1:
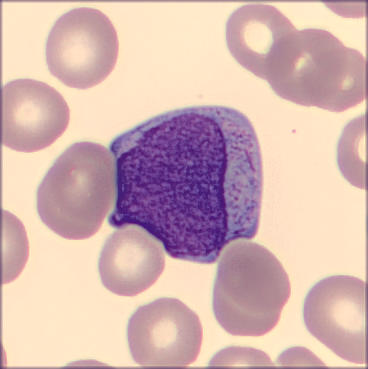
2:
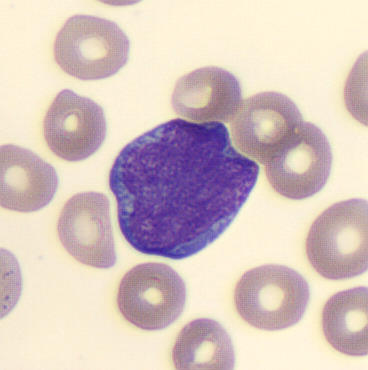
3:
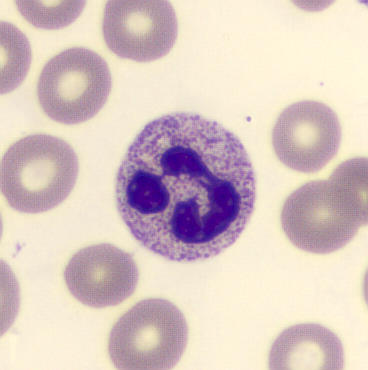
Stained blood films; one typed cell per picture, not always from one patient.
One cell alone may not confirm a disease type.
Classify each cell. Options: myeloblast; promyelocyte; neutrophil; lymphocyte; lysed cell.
1: myeloblast
2: myeloblast
3: neutrophil